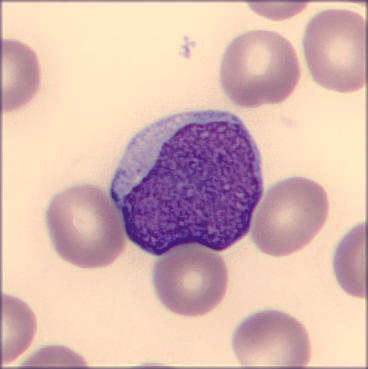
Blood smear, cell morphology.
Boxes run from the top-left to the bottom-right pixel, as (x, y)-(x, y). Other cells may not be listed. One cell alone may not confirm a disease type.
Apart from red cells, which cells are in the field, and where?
Monoblast: (108, 106)-(264, 258)